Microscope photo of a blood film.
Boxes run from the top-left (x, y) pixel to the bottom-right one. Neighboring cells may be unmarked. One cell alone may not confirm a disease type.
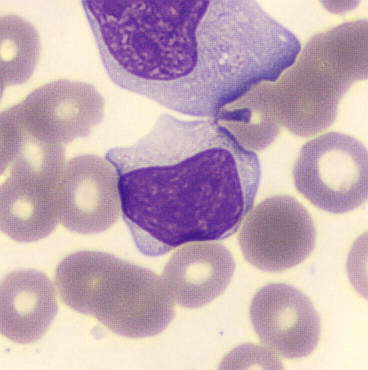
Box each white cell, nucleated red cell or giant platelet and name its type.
Hyperbasophilic/activated lymphocyte: (66, 0) to (286, 115)
Hyperbasophilic/activated lymphocyte: (104, 114) to (262, 259)